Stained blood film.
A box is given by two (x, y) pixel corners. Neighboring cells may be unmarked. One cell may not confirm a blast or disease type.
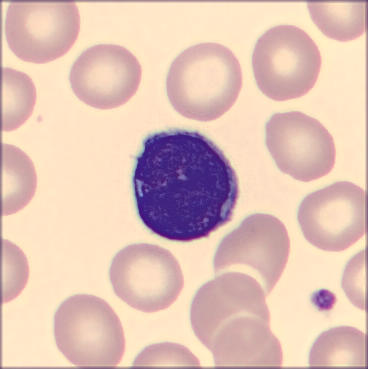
(130, 126)-(240, 241): Sézary cell